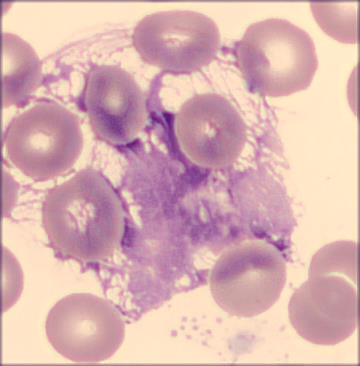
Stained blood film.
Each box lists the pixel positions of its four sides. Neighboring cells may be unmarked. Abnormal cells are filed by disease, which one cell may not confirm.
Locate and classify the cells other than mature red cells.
Lysed cell: left=82, top=65, right=288, bottom=299